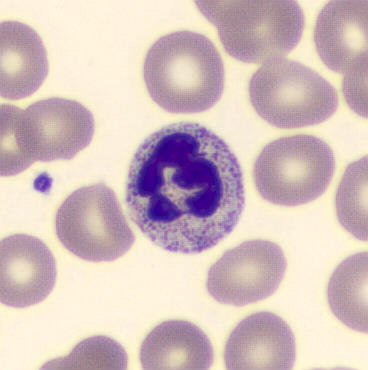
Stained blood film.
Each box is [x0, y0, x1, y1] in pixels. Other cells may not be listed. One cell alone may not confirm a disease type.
Neutrophil: [122, 119, 248, 257]